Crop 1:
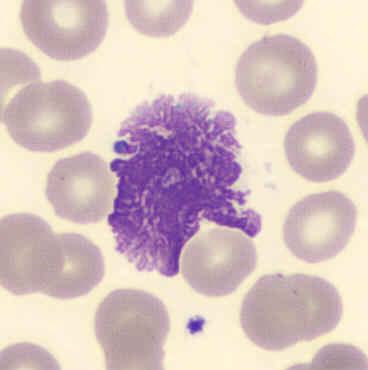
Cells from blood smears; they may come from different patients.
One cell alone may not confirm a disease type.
Lysed cell.
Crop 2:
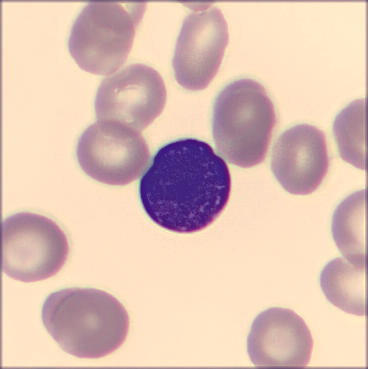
Lymphoblast.
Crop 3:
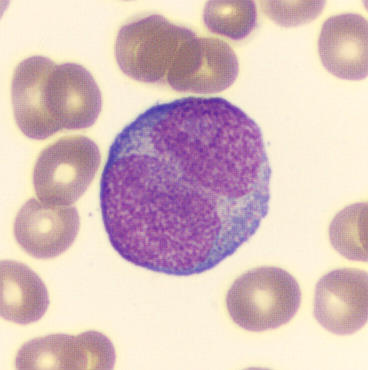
Acute promyelocytic leukemia (AML-M3) cell.